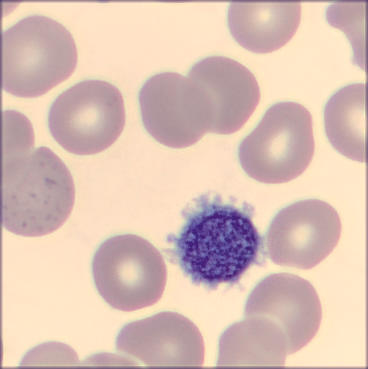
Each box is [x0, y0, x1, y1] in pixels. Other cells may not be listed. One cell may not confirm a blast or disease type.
Peripheral blood smear.
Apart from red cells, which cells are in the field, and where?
Giant platelet: [173, 193, 261, 291]